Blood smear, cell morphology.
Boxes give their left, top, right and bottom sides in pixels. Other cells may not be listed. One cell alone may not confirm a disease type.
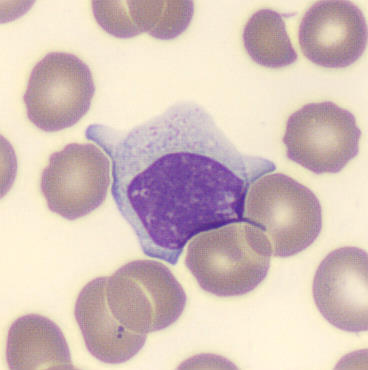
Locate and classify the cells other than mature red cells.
Large granular lymphocyte: left=108, top=103, right=250, bottom=266